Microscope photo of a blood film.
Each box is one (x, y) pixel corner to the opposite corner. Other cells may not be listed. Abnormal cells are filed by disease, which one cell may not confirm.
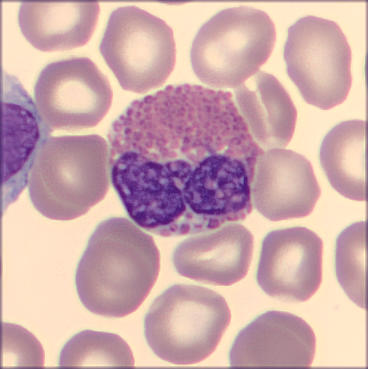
(103, 81) to (260, 239): eosinophil